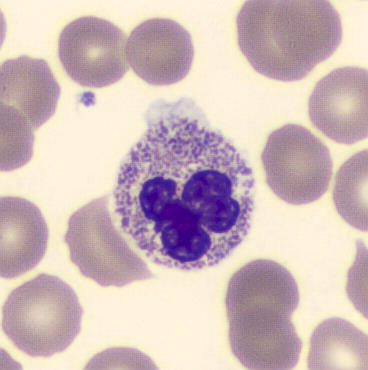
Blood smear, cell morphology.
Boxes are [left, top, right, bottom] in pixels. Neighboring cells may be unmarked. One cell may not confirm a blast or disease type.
[113, 101, 258, 274]: neutrophil